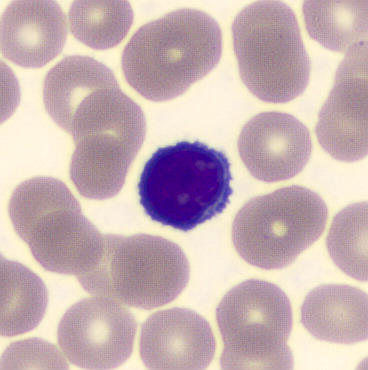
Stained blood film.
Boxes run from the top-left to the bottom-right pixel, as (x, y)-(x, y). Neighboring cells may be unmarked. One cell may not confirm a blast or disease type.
(136, 136)-(236, 232): lymphocyte